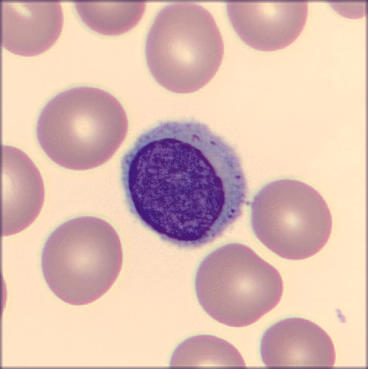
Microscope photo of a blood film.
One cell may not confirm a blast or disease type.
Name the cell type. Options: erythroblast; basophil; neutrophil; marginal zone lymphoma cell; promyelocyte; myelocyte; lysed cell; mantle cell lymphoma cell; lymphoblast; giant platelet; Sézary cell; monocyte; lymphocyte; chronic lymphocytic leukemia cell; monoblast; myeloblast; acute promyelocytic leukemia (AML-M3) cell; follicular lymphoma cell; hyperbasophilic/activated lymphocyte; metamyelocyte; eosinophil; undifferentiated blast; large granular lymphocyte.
The cell is a large granular lymphocyte.